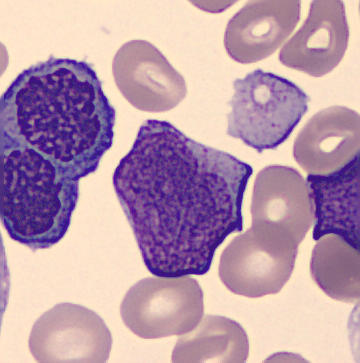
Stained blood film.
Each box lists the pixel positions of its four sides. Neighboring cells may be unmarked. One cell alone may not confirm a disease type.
left=1, top=170, right=74, bottom=241: erythroblast
left=10, top=45, right=95, bottom=151: erythroblast
left=110, top=116, right=250, bottom=280: myeloblast
3 cells are marked: erythroblast (2) and myeloblast (1).